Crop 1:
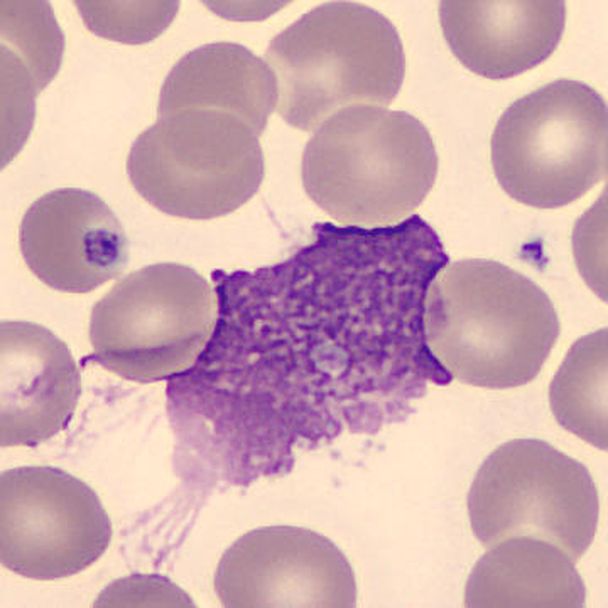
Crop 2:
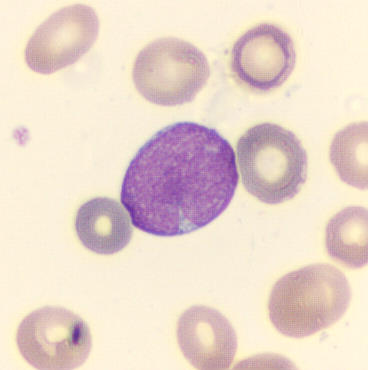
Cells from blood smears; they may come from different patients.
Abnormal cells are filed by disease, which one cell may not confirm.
Crop 1: lysed cell
Crop 2: lymphoblast